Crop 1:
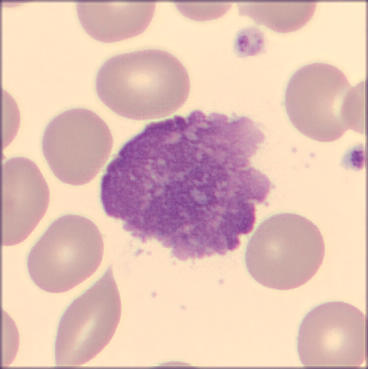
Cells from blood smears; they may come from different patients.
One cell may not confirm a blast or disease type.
Lysed cell.
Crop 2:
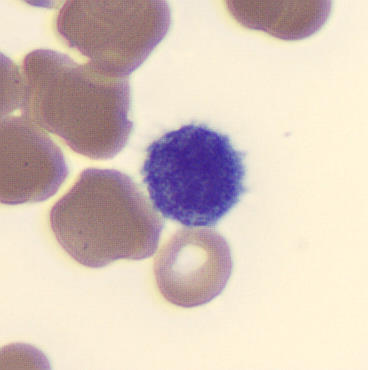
Giant platelet.
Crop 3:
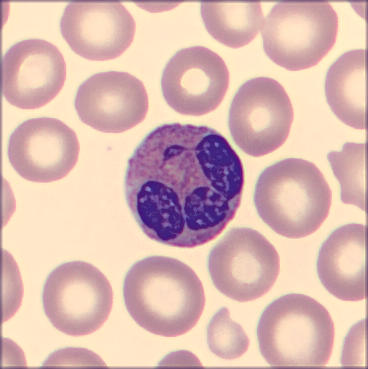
Eosinophil.
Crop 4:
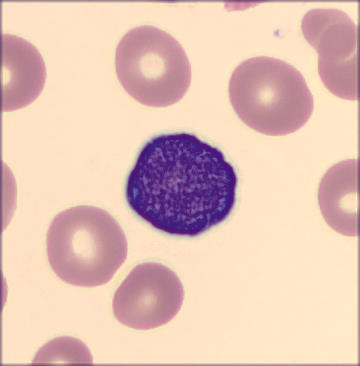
Lymphoblast.